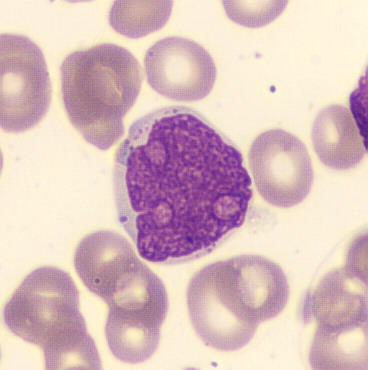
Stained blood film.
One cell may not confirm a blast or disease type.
This is a lymphoblast.